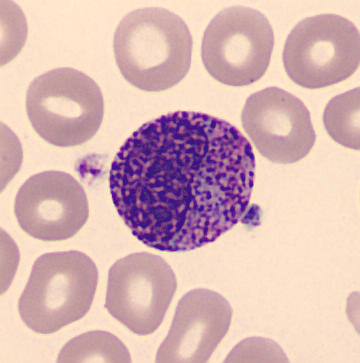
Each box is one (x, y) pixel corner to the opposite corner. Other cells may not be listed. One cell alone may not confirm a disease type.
Microscope photo of a blood film.
(107, 106) to (257, 253): metamyelocyte